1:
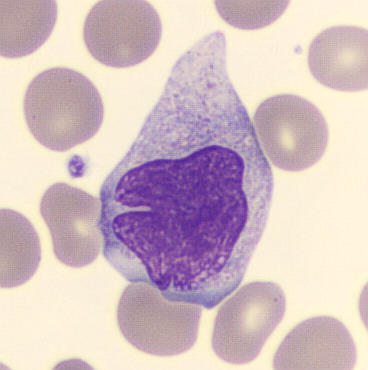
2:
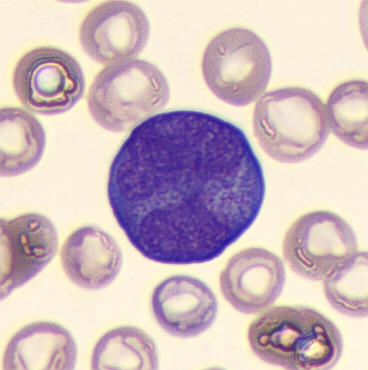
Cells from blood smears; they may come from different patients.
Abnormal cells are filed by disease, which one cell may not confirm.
1: monocyte
2: acute promyelocytic leukemia (AML-M3) cell